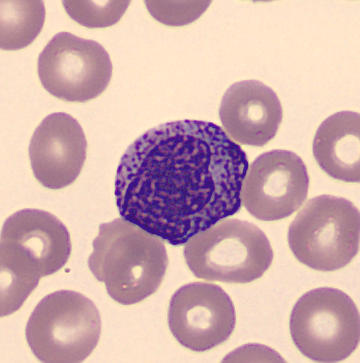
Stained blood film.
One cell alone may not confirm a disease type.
This is a metamyelocyte.